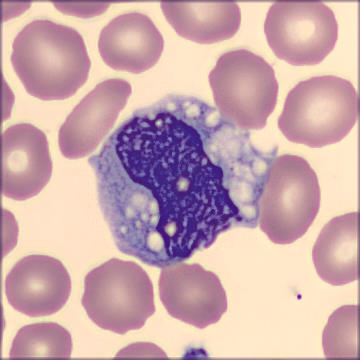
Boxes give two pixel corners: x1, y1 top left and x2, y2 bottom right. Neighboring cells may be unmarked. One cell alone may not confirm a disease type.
Microscope photo of a blood film.
Monocyte: x1=91 y1=92 x2=261 y2=271